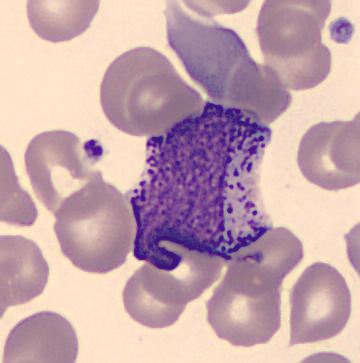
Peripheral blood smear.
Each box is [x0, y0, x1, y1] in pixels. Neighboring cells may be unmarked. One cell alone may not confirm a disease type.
Basophil: [128, 100, 271, 288]